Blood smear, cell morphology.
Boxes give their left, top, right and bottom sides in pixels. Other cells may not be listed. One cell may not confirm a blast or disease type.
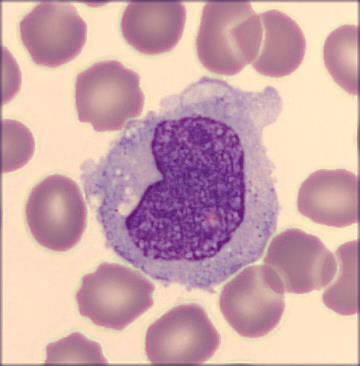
left=88, top=75, right=282, bottom=293: monocyte